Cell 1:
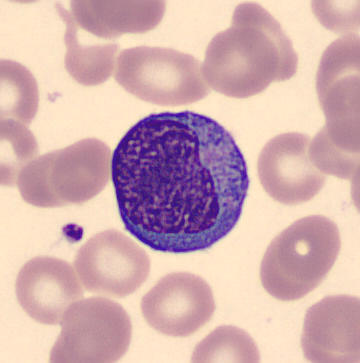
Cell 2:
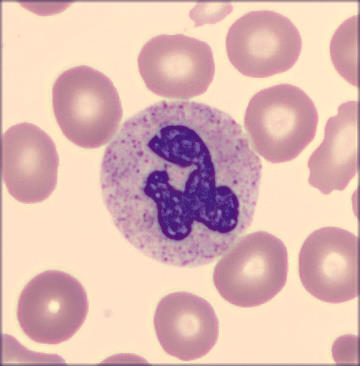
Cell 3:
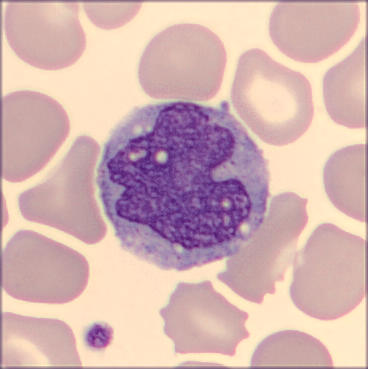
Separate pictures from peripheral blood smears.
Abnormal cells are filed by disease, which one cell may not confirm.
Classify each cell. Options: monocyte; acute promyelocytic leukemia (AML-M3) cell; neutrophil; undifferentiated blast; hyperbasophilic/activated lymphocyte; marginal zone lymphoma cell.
Cell 1: hyperbasophilic/activated lymphocyte
Cell 2: neutrophil
Cell 3: monocyte